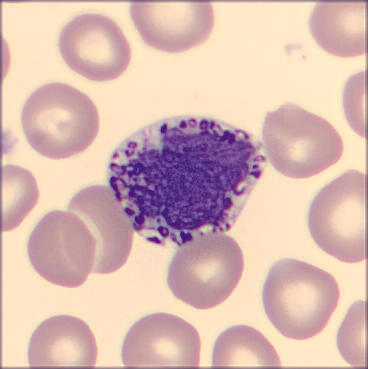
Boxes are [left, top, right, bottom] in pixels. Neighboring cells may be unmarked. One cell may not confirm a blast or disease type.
Blood smear, cell morphology.
[106, 112, 264, 247]: basophil